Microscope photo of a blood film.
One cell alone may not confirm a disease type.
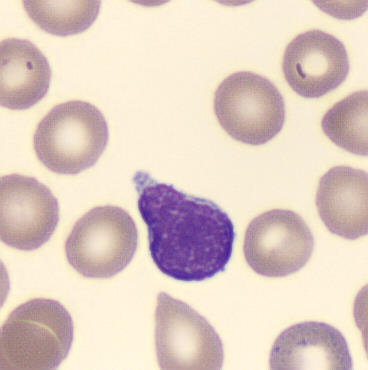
Lymphoblast.